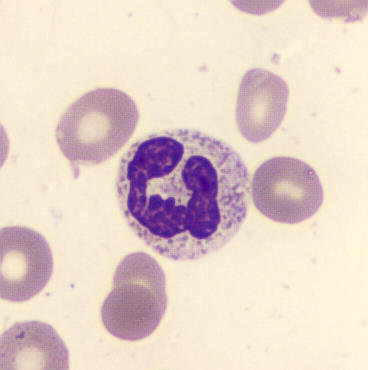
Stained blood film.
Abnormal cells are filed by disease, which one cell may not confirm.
Neutrophil.